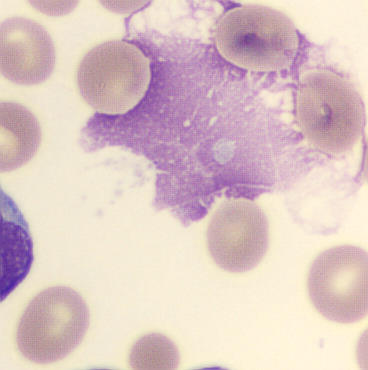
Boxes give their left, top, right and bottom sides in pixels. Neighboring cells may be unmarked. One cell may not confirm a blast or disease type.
Microscope photo of a blood film.
left=81, top=13, right=346, bottom=226: lysed cell